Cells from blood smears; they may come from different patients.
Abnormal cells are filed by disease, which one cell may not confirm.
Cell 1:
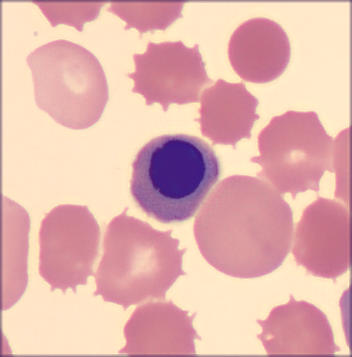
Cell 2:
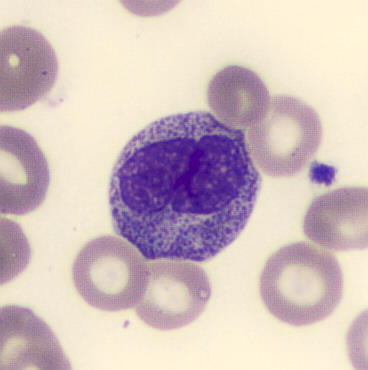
Cell 1: erythroblast
Cell 2: metamyelocyte